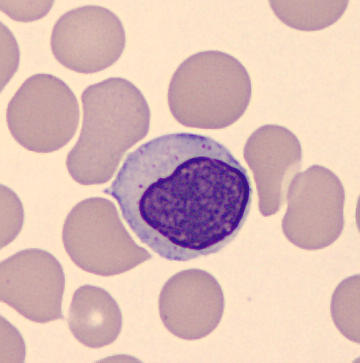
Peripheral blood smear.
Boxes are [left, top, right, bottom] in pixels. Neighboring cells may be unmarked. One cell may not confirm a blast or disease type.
[112, 131, 252, 263]: large granular lymphocyte